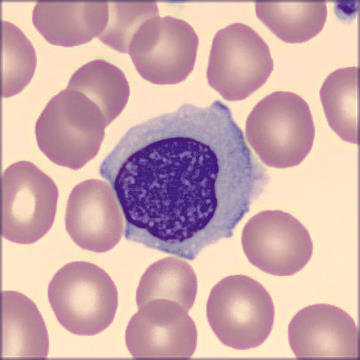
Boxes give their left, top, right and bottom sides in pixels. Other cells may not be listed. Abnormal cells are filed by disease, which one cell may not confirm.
Peripheral blood smear.
Large granular lymphocyte: left=100, top=103, right=264, bottom=260